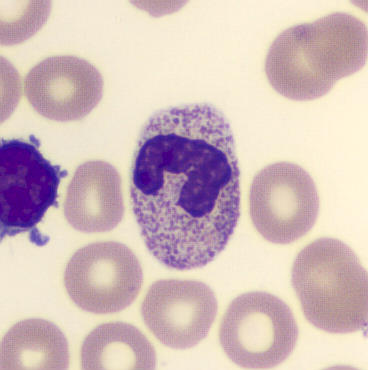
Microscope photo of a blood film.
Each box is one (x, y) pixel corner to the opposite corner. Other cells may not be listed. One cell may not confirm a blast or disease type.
Neutrophil: (127, 102) to (244, 271)